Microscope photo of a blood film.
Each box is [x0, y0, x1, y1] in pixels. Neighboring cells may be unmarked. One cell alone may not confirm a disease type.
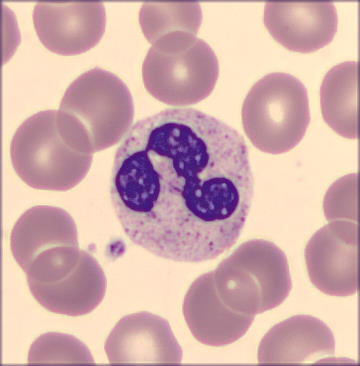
[110, 107, 254, 264]: neutrophil